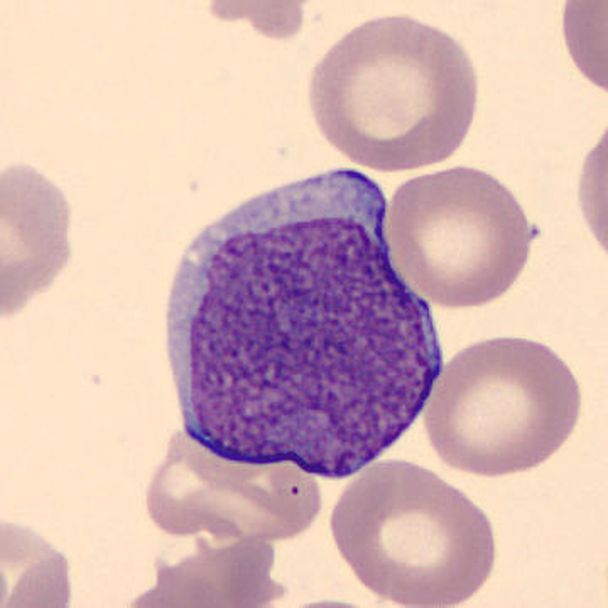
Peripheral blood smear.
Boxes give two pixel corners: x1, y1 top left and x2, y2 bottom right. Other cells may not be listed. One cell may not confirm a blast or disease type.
x1=159 y1=168 x2=441 y2=482: myeloblast